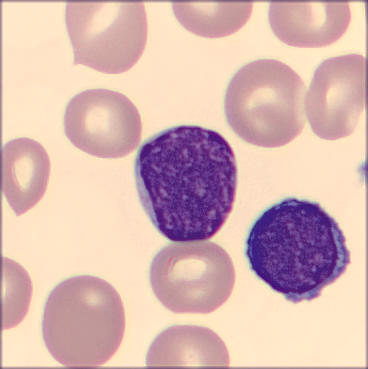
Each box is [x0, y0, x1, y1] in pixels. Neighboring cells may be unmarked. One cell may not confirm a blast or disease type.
Blood smear, cell morphology.
[133, 121, 239, 241]: lymphoblast
[243, 194, 351, 303]: lymphoblast